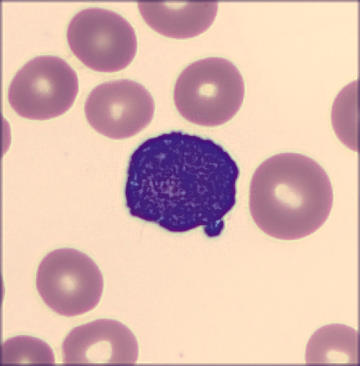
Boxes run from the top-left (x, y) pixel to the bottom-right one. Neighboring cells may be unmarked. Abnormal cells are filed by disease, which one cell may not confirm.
Stained blood film.
(123, 129) to (239, 235): lymphoblast